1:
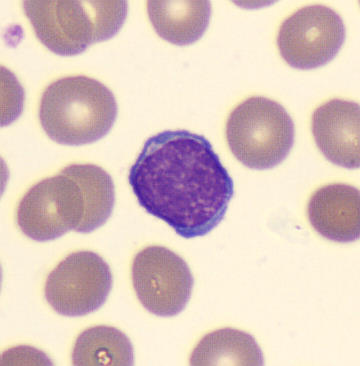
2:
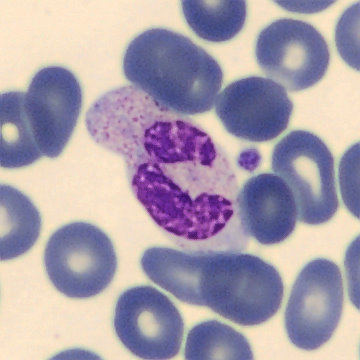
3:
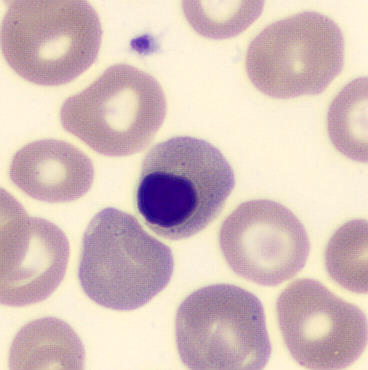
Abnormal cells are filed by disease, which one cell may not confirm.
Separate pictures from peripheral blood smears.
1: lymphocyte
2: neutrophil
3: erythroblast